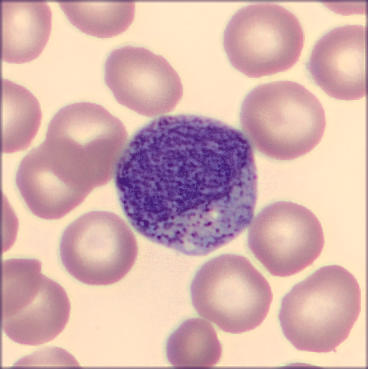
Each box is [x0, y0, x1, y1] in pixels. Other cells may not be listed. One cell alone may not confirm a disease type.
Stained blood film.
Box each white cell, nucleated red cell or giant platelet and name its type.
Myelocyte: [114, 112, 259, 259]